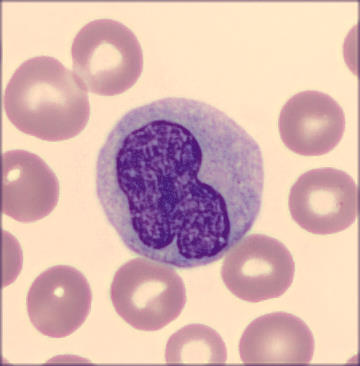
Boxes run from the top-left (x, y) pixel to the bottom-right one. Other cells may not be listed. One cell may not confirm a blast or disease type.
Stained blood film.
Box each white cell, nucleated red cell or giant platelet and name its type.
Monocyte: (94, 97) to (264, 272)